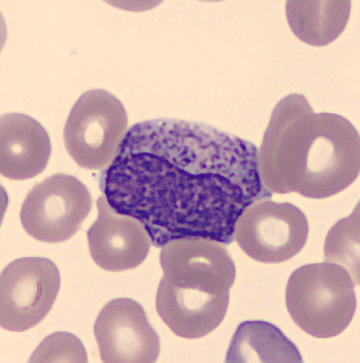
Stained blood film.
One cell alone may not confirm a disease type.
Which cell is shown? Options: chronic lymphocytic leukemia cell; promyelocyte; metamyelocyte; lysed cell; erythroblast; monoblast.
Metamyelocyte.